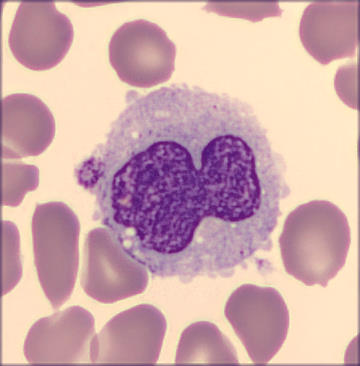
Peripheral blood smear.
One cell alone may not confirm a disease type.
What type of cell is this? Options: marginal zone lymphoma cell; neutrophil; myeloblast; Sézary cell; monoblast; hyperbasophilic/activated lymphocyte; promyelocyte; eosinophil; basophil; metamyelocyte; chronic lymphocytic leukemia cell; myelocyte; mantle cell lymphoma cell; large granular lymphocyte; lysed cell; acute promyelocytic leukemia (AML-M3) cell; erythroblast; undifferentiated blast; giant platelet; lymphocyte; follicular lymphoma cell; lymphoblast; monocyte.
Monocyte.